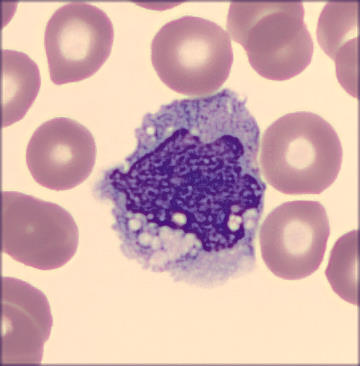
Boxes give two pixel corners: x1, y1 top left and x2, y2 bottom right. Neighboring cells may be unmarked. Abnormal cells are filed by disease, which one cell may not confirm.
Peripheral blood smear.
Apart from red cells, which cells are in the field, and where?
Monocyte: x1=95 y1=88 x2=265 y2=290